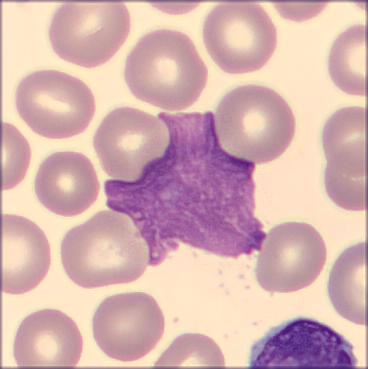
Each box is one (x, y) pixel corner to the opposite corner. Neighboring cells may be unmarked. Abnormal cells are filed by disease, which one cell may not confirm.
Peripheral blood smear.
Lysed cell: (104, 114) to (264, 264)